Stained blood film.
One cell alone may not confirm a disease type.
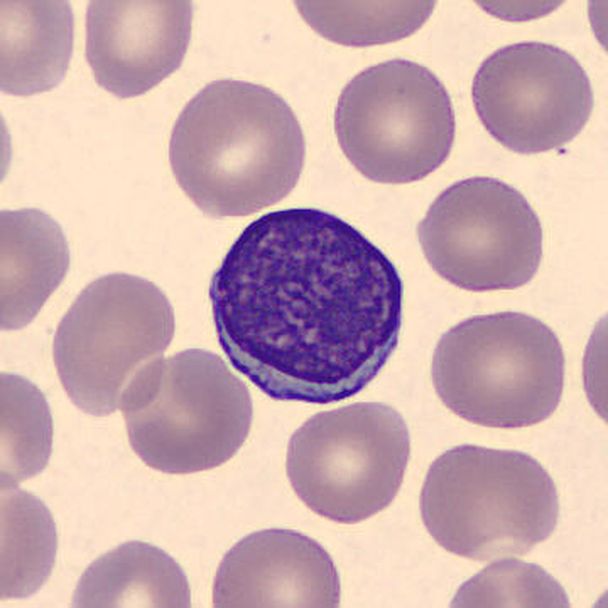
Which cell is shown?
Lymphocyte.